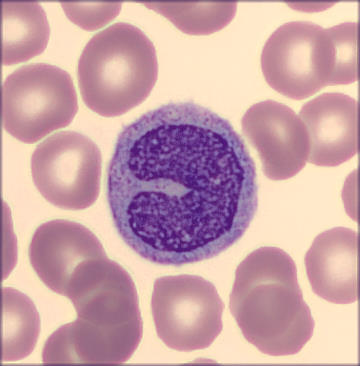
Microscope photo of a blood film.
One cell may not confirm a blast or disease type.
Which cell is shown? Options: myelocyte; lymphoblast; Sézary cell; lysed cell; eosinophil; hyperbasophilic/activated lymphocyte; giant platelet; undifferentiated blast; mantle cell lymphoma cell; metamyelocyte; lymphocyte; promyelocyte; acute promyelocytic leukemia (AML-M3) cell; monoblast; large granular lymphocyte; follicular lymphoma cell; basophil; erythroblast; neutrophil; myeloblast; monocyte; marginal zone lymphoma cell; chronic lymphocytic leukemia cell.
The cell is a monocyte.